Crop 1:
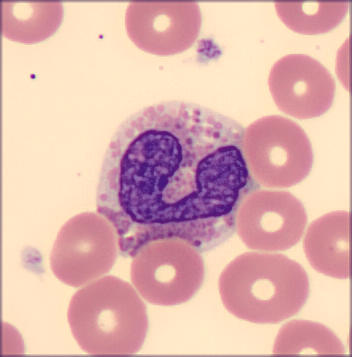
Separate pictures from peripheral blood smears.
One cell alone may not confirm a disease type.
Eosinophil.
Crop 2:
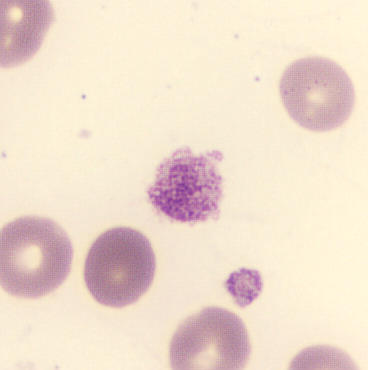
Giant platelet.
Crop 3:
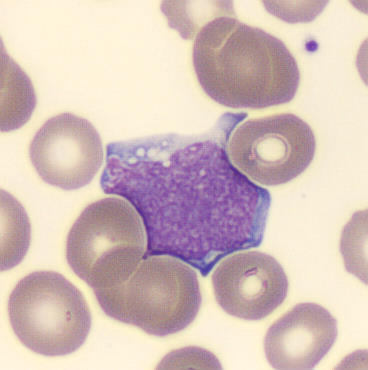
Undifferentiated blast.
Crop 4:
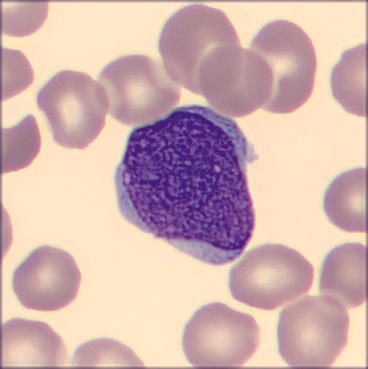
Myeloblast.
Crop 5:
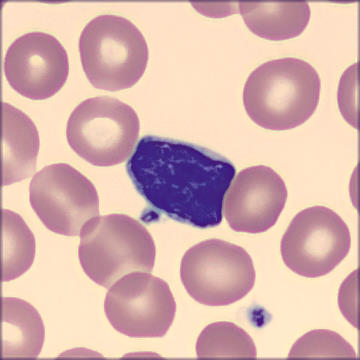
Chronic lymphocytic leukemia cell.
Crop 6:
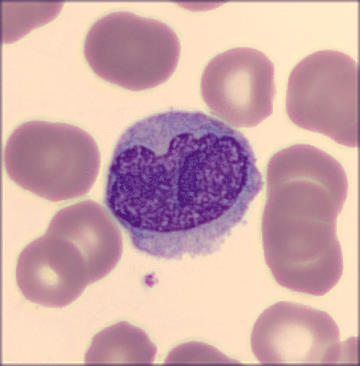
Monocyte.